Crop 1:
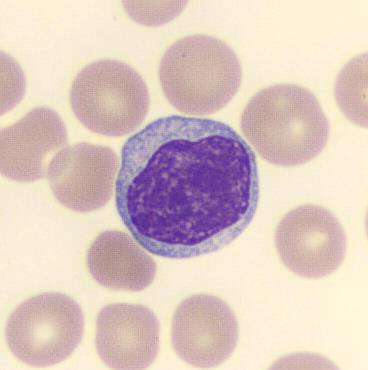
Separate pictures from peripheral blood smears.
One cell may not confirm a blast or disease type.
Marginal zone lymphoma cell.
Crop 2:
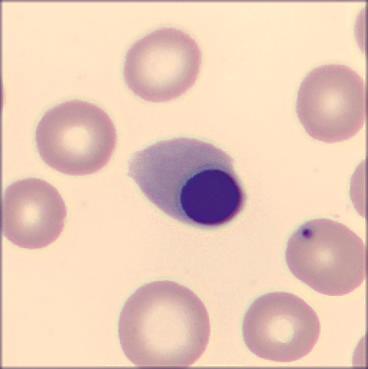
Erythroblast.
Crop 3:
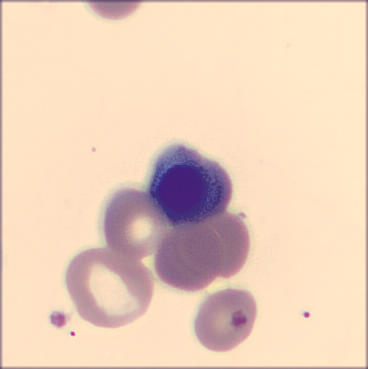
Erythroblast.